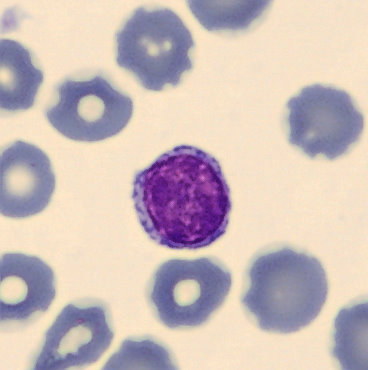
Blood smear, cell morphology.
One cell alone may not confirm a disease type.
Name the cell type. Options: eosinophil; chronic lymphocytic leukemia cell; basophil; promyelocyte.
This is a chronic lymphocytic leukemia cell.